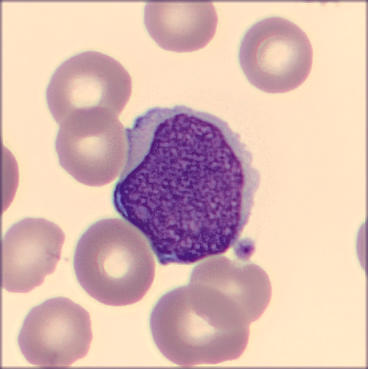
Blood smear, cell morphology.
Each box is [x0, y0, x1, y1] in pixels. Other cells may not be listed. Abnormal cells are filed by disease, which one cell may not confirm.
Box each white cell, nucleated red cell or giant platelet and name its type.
Myeloblast: [111, 105, 257, 266]